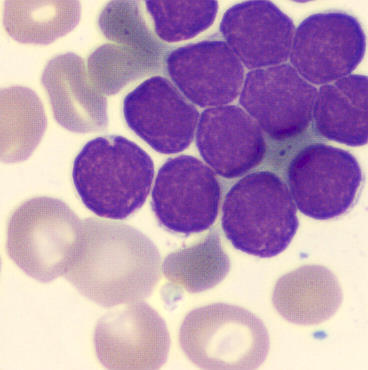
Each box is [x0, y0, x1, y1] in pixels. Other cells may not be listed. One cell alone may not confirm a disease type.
Peripheral blood smear.
10 cells are marked: follicular lymphoma cell (10).
Follicular lymphoma cell: [61, 119, 153, 218]
Follicular lymphoma cell: [124, 63, 177, 133]
Follicular lymphoma cell: [155, 25, 240, 107]
Follicular lymphoma cell: [165, 157, 211, 232]
Follicular lymphoma cell: [196, 104, 265, 177]
Follicular lymphoma cell: [220, 170, 300, 258]
Follicular lymphoma cell: [248, 60, 287, 130]
Follicular lymphoma cell: [285, 142, 364, 220]
Follicular lymphoma cell: [291, 15, 344, 63]
Follicular lymphoma cell: [311, 72, 367, 145]